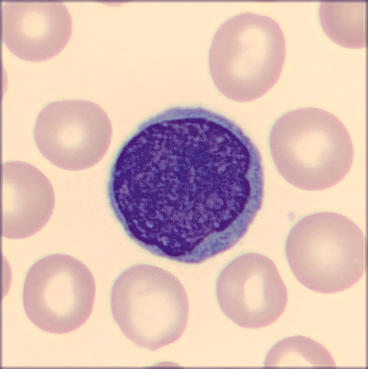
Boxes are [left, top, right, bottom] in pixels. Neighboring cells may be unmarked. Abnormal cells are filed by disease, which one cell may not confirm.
Microscope photo of a blood film.
Sézary cell: [105, 105, 266, 265]